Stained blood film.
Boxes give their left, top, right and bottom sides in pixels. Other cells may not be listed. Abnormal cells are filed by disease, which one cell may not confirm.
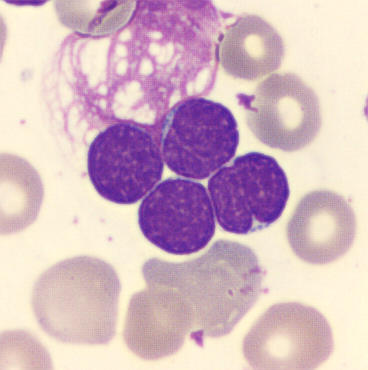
5 cells are marked: follicular lymphoma cell (4) and lysed cell (1).
left=77, top=2, right=215, bottom=91: lysed cell
left=84, top=118, right=165, bottom=204: follicular lymphoma cell
left=136, top=176, right=216, bottom=257: follicular lymphoma cell
left=160, top=96, right=238, bottom=179: follicular lymphoma cell
left=208, top=151, right=292, bottom=235: follicular lymphoma cell